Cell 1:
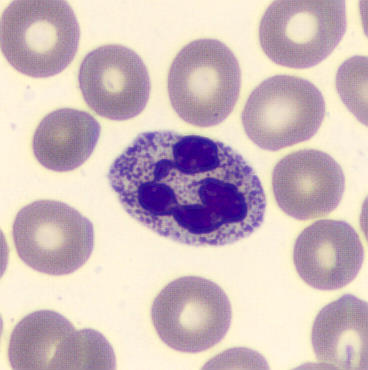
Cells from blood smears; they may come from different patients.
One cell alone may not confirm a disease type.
Neutrophil.
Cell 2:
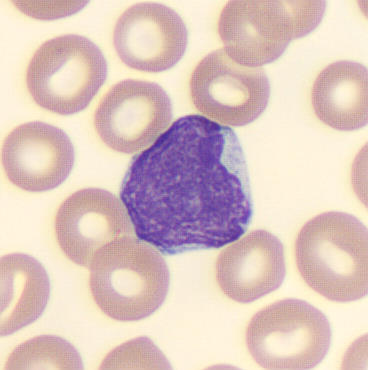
Lymphoblast.
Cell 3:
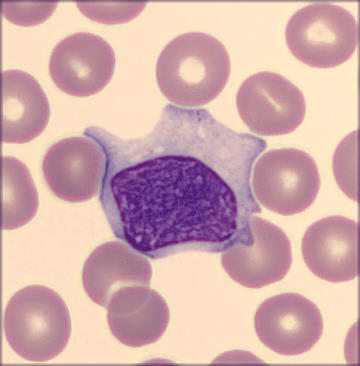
Hyperbasophilic/activated lymphocyte.